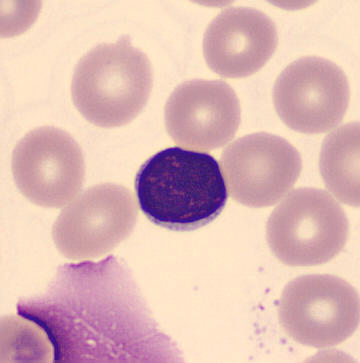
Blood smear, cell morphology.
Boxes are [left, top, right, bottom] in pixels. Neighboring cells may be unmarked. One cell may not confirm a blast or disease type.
[133, 145, 228, 233]: chronic lymphocytic leukemia cell